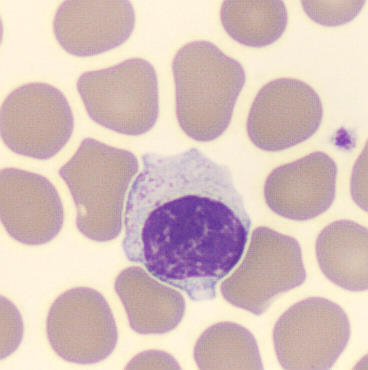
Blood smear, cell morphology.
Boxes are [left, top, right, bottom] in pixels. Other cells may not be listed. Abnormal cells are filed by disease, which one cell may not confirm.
Large granular lymphocyte: [122, 147, 254, 303]